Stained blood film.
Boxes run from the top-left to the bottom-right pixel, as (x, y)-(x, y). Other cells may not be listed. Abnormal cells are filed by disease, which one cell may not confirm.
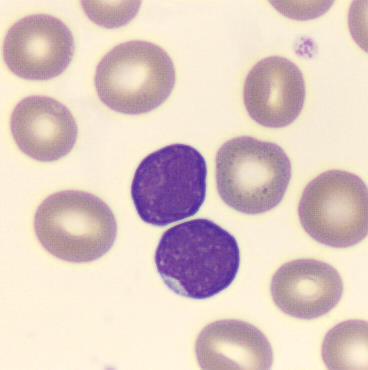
(128, 139)-(208, 226): follicular lymphoma cell
(153, 217)-(241, 300): follicular lymphoma cell